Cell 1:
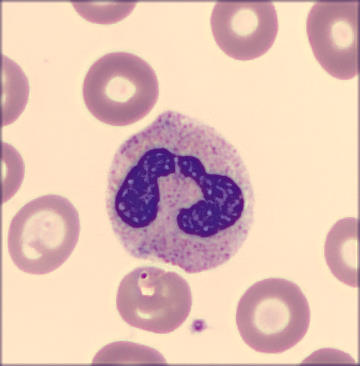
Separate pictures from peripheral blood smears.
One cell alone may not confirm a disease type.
Neutrophil.
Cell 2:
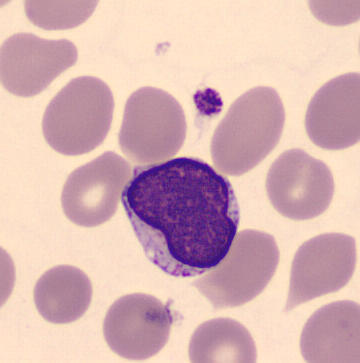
Large granular lymphocyte.
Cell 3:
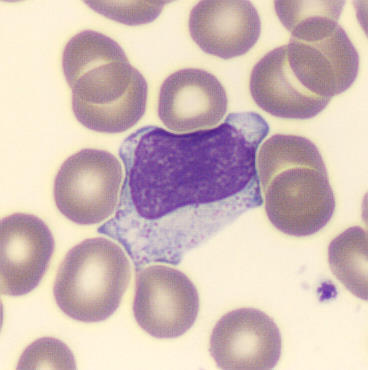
Large granular lymphocyte.